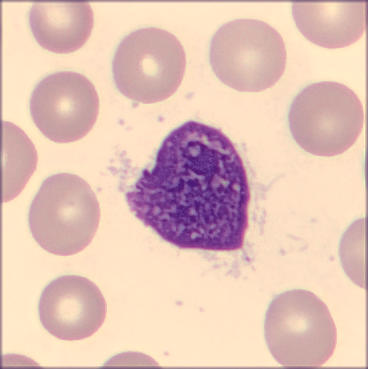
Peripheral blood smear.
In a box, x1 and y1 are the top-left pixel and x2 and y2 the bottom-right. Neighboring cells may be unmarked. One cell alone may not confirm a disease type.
x1=124 y1=118 x2=252 y2=259: lysed cell